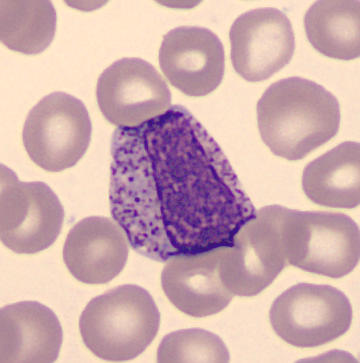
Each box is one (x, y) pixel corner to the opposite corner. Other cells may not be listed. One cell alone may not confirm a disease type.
Peripheral blood smear.
(106, 104) to (253, 265): myelocyte